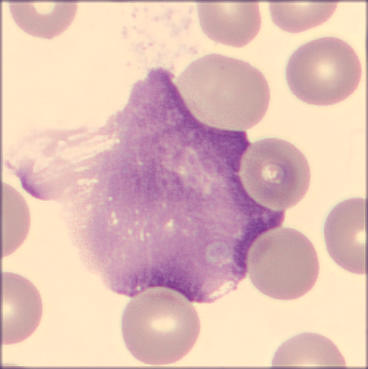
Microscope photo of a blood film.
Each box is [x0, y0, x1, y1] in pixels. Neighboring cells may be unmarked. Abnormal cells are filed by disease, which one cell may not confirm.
Lysed cell: [63, 70, 278, 306]